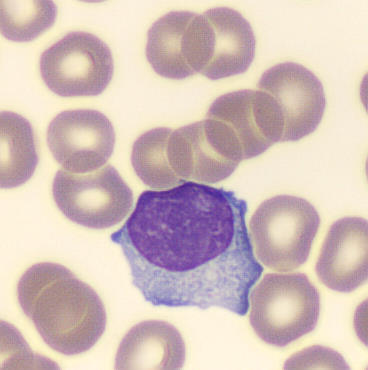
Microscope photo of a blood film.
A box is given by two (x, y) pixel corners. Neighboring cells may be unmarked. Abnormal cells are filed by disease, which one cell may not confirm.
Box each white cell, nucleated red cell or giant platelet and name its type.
Hyperbasophilic/activated lymphocyte: (115, 178)-(263, 315)